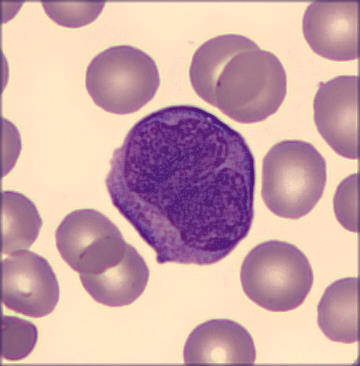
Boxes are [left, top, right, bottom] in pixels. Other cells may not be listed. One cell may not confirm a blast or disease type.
Stained blood film.
[105, 105, 256, 266]: acute promyelocytic leukemia (AML-M3) cell